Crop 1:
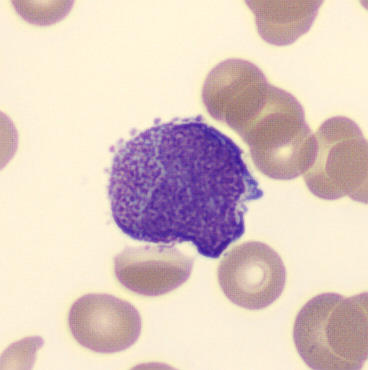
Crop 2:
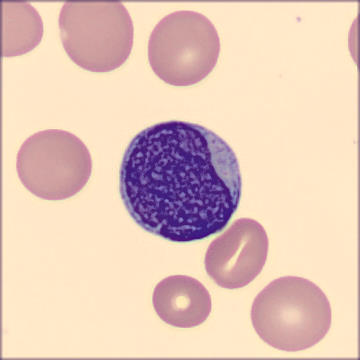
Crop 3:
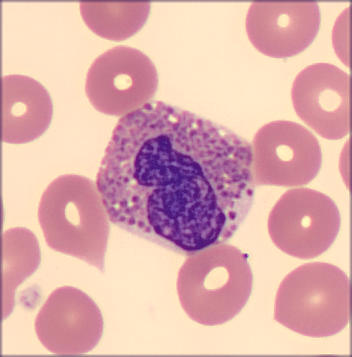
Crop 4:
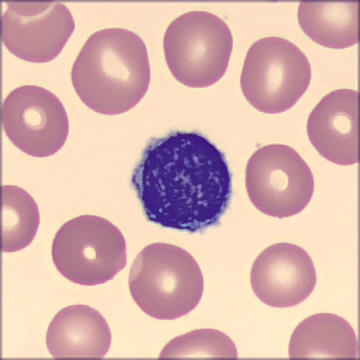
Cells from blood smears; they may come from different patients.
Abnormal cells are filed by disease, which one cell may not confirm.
Crop 1: acute promyelocytic leukemia (AML-M3) cell
Crop 2: undifferentiated blast
Crop 3: eosinophil
Crop 4: chronic lymphocytic leukemia cell